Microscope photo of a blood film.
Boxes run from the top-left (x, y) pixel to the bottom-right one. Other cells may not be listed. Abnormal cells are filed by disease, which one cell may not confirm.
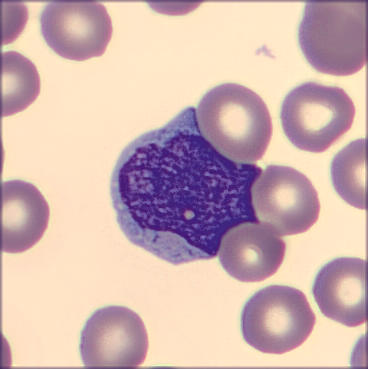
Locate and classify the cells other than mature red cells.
Lymphoblast: (107, 108) to (262, 265)